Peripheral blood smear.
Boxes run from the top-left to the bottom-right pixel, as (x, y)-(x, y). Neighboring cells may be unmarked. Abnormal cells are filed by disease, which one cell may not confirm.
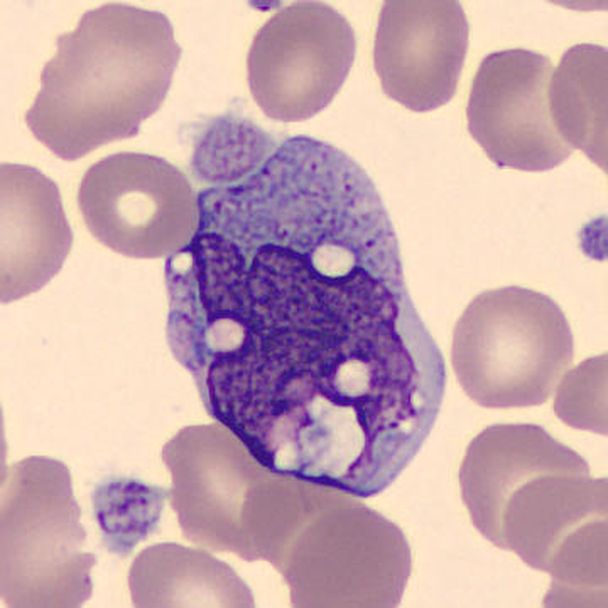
Monocyte: (159, 113)-(441, 506)